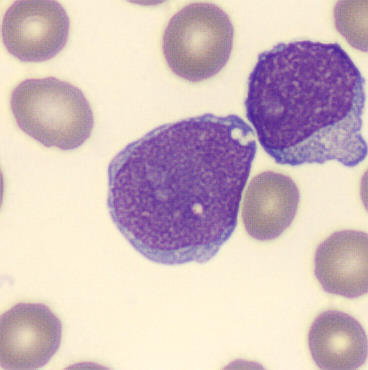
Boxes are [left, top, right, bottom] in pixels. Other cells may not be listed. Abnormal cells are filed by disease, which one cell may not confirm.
Stained blood film.
Undifferentiated blast: [103, 112, 256, 267]
Undifferentiated blast: [243, 36, 366, 170]